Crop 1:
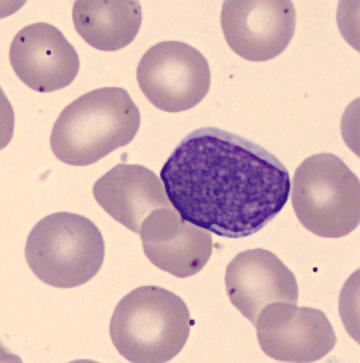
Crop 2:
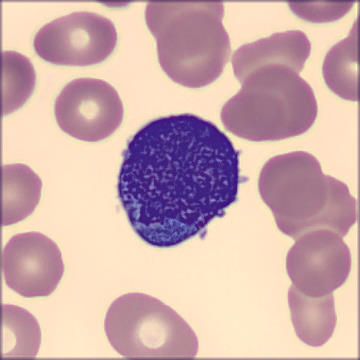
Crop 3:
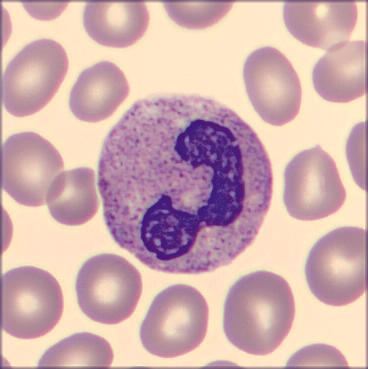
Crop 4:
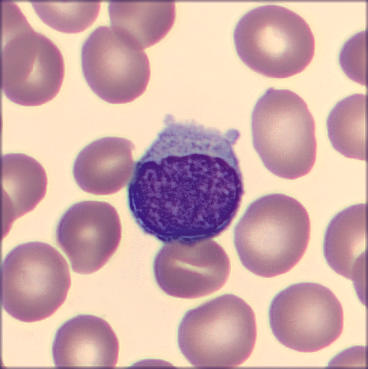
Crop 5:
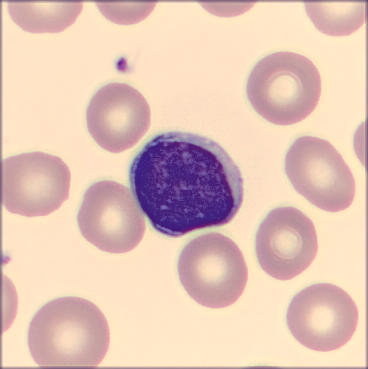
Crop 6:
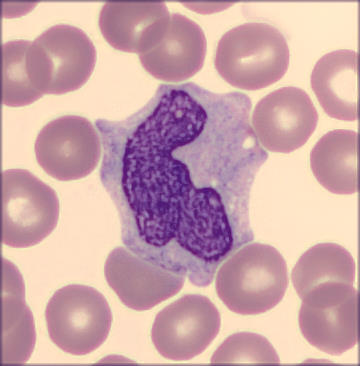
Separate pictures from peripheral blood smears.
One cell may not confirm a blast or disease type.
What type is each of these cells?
Crop 1: mantle cell lymphoma cell
Crop 2: acute promyelocytic leukemia (AML-M3) cell
Crop 3: neutrophil
Crop 4: lymphocyte
Crop 5: chronic lymphocytic leukemia cell
Crop 6: monocyte